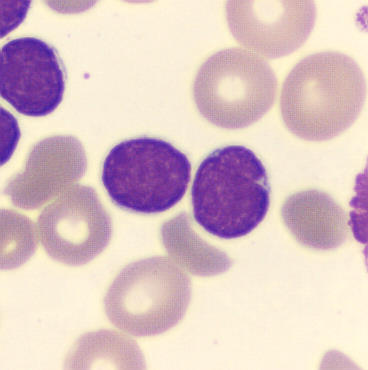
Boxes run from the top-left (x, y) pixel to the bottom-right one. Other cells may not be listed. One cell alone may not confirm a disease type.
Peripheral blood smear.
Follicular lymphoma cell: (99, 133) to (191, 215)
Follicular lymphoma cell: (189, 141) to (273, 239)